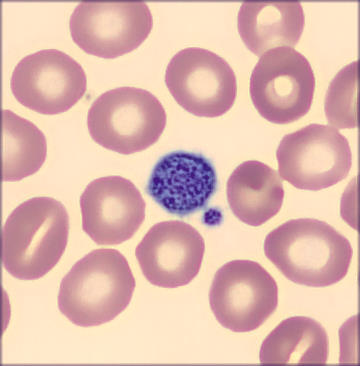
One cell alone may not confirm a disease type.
Stained blood film.
The cell is a giant platelet.